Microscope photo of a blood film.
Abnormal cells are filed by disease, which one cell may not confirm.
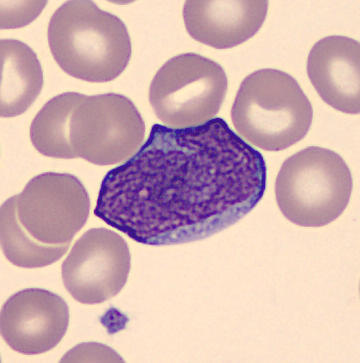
Lymphoblast.